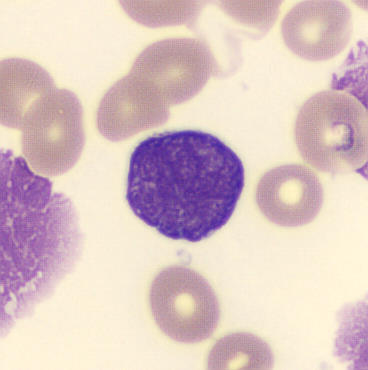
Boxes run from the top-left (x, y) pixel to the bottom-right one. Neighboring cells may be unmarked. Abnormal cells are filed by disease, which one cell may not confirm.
Stained blood film.
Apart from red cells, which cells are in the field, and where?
Lysed cell: (0, 108) to (84, 323)
Mantle cell lymphoma cell: (123, 125) to (248, 244)